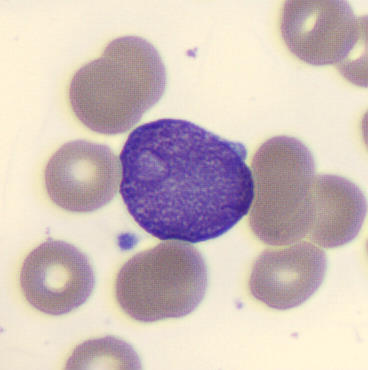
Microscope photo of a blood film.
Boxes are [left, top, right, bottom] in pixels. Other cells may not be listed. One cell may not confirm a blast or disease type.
Undifferentiated blast: [114, 114, 257, 245]